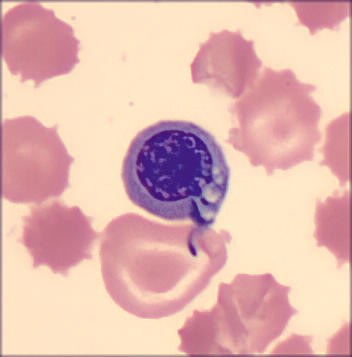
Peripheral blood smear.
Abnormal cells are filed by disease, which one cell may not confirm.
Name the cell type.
Erythroblast.